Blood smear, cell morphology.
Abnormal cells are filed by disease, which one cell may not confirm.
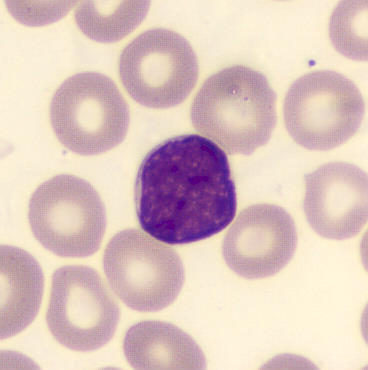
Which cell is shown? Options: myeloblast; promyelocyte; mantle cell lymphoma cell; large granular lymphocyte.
Mantle cell lymphoma cell.